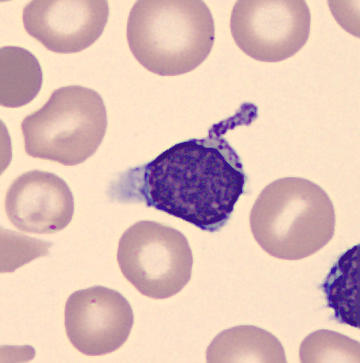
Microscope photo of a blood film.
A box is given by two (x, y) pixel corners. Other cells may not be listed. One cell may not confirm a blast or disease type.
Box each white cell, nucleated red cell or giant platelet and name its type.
Large granular lymphocyte: (116, 131)-(248, 233)
Large granular lymphocyte: (319, 238)-(360, 327)